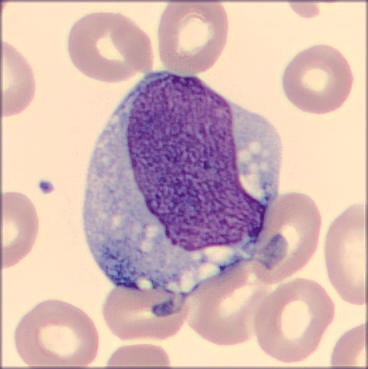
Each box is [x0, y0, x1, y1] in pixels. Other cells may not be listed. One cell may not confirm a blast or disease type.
Microscope photo of a blood film.
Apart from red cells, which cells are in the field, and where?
Monoblast: [81, 65, 275, 318]